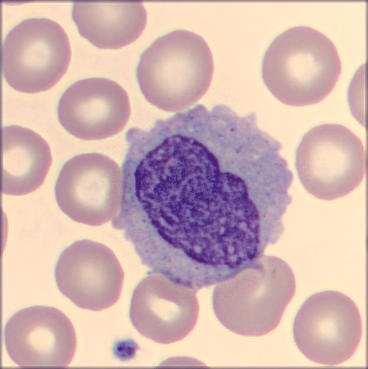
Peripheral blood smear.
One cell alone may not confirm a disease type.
Monocyte.